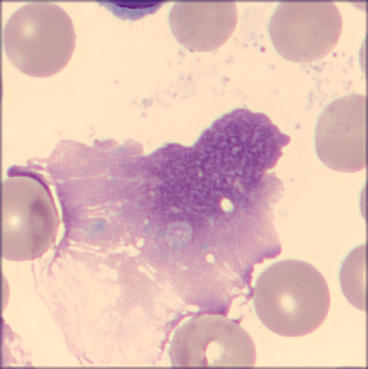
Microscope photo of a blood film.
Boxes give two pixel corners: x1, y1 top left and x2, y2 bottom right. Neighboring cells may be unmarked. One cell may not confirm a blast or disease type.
x1=132 y1=107 x2=284 y2=317: lysed cell